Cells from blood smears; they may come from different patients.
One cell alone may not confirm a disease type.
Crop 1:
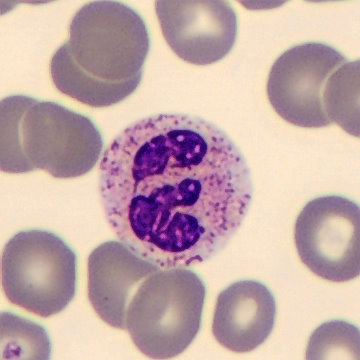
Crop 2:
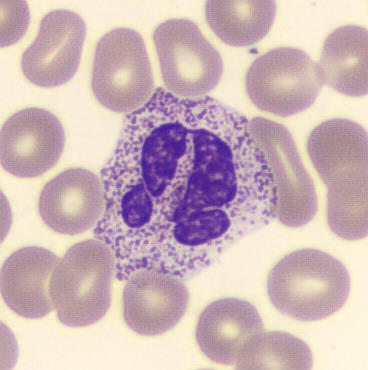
Crop 1: neutrophil
Crop 2: neutrophil